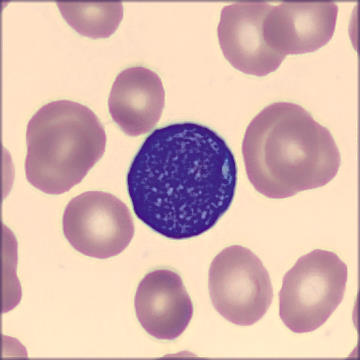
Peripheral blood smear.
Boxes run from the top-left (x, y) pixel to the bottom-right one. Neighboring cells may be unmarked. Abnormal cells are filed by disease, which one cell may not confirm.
(125, 119) to (239, 241): undifferentiated blast